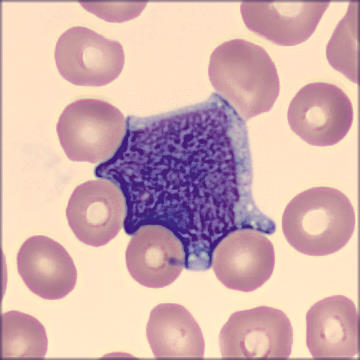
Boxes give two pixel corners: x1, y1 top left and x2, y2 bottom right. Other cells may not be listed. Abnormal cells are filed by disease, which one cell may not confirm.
Peripheral blood smear.
x1=96 y1=96 x2=260 y2=271: lymphoblast